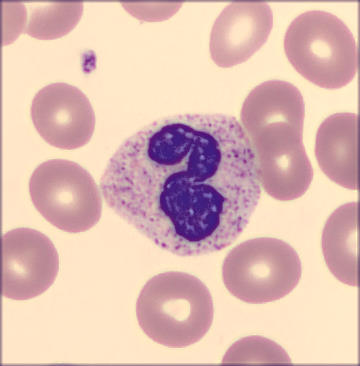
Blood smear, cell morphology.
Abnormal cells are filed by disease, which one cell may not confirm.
Cell type: neutrophil.